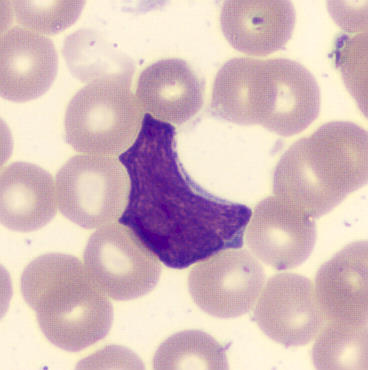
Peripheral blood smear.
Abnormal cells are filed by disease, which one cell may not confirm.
Classified as a follicular lymphoma cell.